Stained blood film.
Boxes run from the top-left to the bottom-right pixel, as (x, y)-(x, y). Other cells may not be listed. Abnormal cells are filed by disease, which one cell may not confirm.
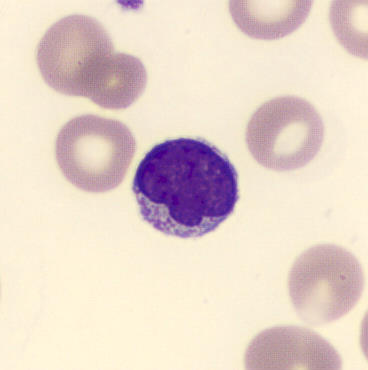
Large granular lymphocyte: (131, 134)-(241, 241)